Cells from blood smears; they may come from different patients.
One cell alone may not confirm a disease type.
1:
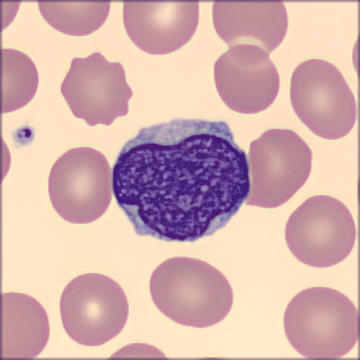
Chronic lymphocytic leukemia cell.
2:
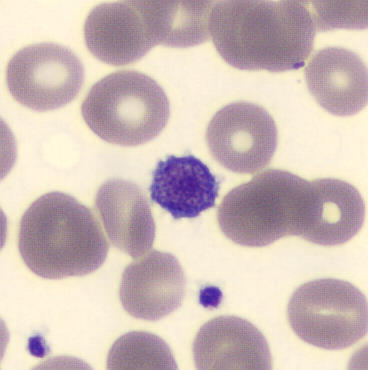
Giant platelet.
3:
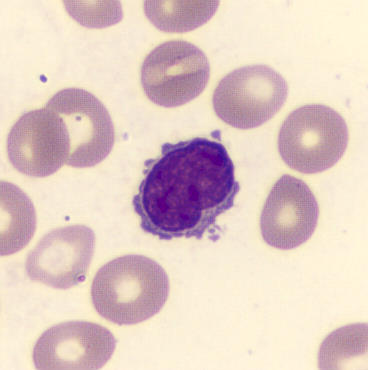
Lymphocyte.